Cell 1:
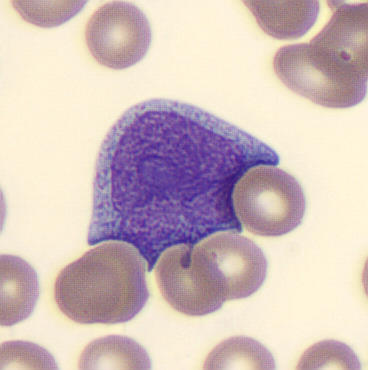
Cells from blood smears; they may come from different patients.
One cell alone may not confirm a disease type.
Myeloblast.
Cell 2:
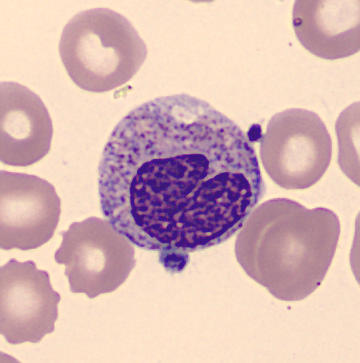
Metamyelocyte.
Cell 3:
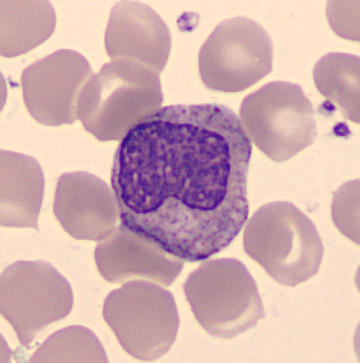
Metamyelocyte.